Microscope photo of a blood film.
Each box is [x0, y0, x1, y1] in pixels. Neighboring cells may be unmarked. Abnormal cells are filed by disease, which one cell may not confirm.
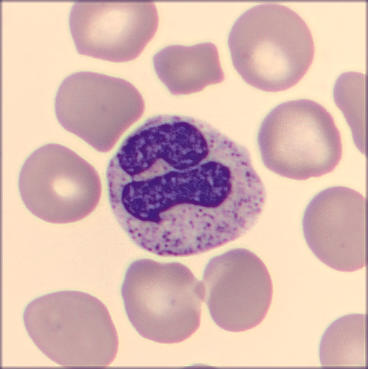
[104, 113, 265, 260]: neutrophil